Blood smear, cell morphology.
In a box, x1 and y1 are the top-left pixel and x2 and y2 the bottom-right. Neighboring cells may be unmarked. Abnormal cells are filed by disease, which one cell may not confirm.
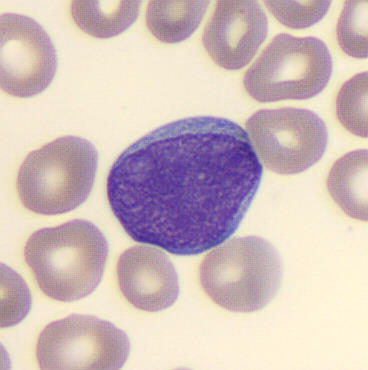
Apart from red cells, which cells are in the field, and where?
Myeloblast: x1=104 y1=112 x2=266 y2=258